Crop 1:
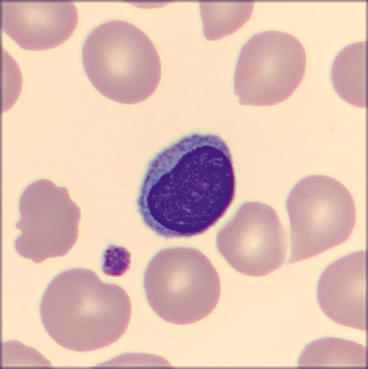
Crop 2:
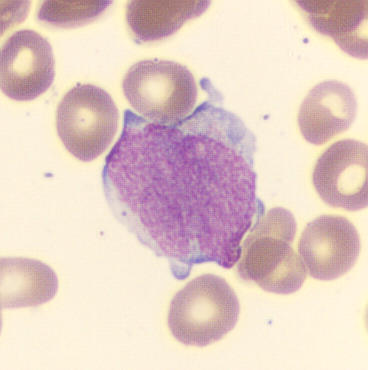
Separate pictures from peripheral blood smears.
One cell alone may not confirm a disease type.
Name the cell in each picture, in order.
Crop 1: lymphocyte
Crop 2: acute promyelocytic leukemia (AML-M3) cell